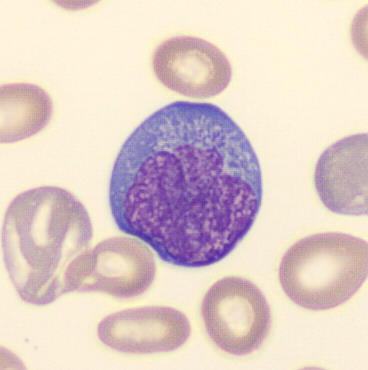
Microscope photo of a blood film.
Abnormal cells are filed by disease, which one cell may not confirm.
Hyperbasophilic/activated lymphocyte.